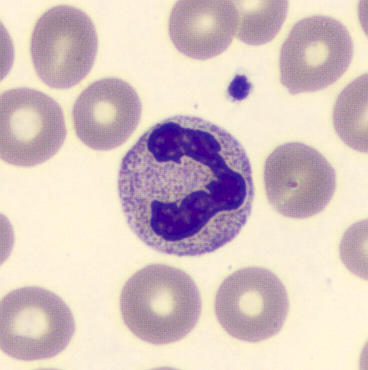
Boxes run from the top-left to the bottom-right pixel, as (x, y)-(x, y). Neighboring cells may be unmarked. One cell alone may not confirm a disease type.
Microscope photo of a blood film.
(114, 112)-(257, 261): neutrophil